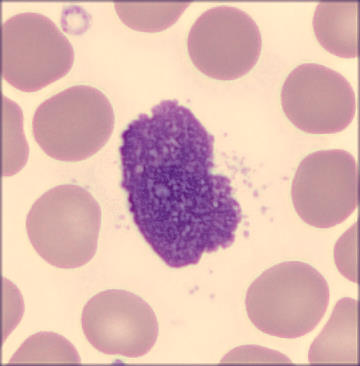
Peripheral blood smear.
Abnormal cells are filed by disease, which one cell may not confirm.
Lysed cell.